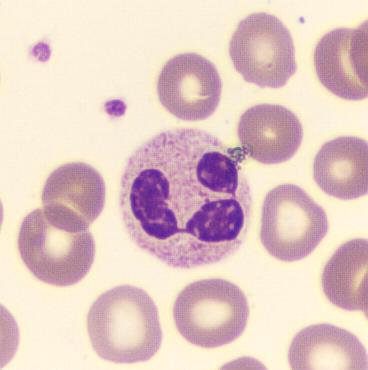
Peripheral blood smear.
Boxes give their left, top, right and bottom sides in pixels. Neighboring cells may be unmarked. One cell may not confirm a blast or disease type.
Neutrophil: left=117, top=124, right=254, bottom=271